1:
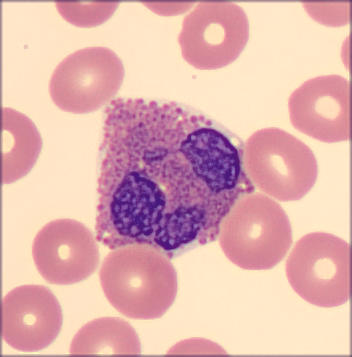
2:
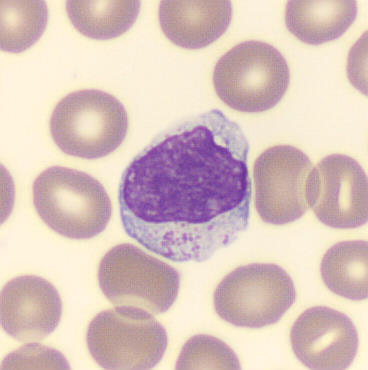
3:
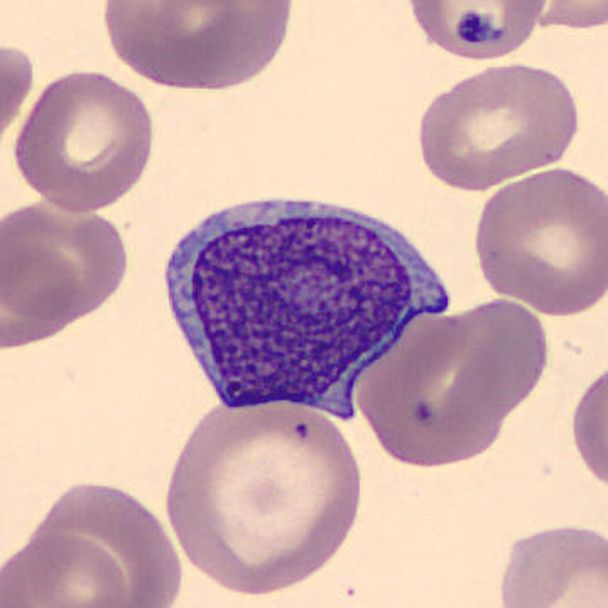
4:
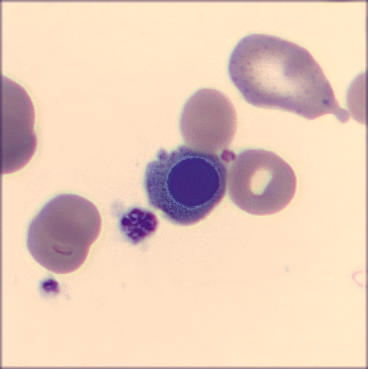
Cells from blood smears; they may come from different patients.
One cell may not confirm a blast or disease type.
1: eosinophil
2: large granular lymphocyte
3: myeloblast
4: erythroblast